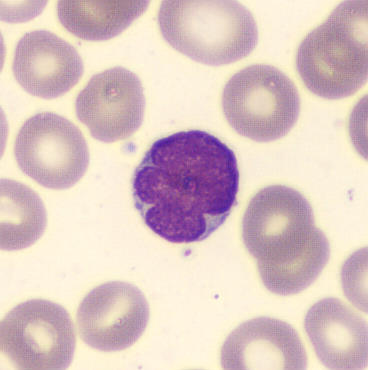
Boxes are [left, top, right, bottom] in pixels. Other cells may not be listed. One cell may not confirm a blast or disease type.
Microscope photo of a blood film.
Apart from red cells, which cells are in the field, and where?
Mantle cell lymphoma cell: [129, 126, 242, 245]